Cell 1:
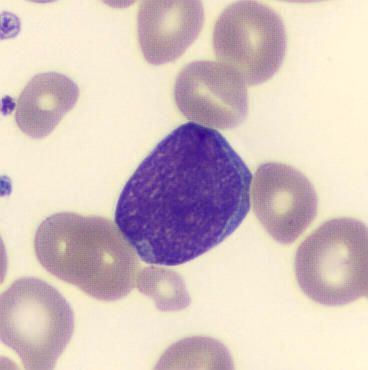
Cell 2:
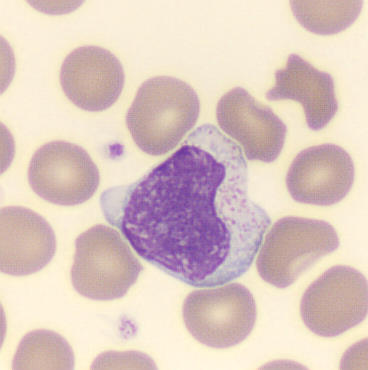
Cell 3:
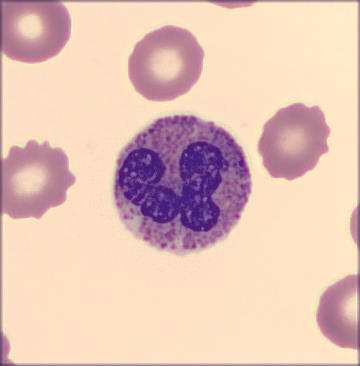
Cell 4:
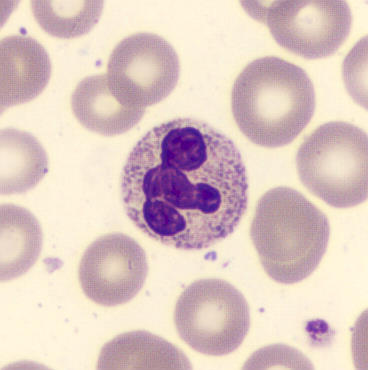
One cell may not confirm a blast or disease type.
Stained blood films; one typed cell per picture, not always from one patient.
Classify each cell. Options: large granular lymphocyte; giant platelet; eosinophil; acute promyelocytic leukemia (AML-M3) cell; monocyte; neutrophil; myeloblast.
Cell 1: myeloblast
Cell 2: large granular lymphocyte
Cell 3: eosinophil
Cell 4: neutrophil